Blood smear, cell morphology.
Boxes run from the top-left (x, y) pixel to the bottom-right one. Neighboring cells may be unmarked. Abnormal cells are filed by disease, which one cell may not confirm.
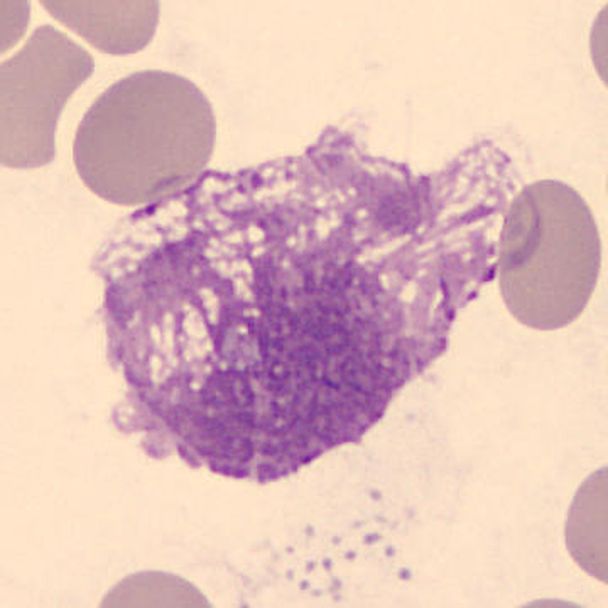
(94, 115) to (512, 488): lysed cell